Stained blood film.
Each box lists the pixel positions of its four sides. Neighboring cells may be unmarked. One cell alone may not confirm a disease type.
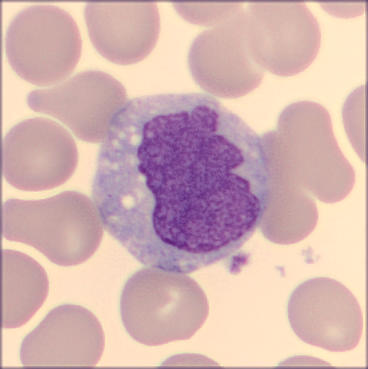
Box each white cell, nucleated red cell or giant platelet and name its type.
Monocyte: left=91, top=89, right=270, bottom=276